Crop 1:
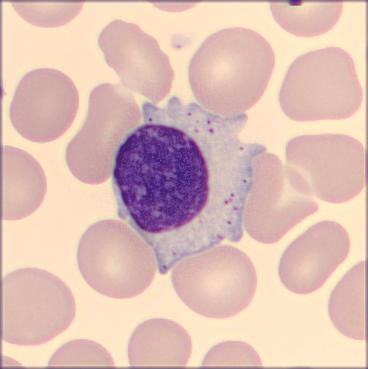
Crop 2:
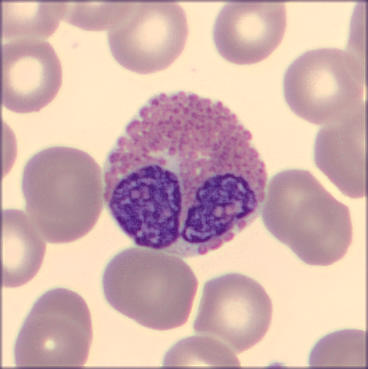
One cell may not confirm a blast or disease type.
Stained blood films; one typed cell per picture, not always from one patient.
Crop 1: large granular lymphocyte
Crop 2: eosinophil